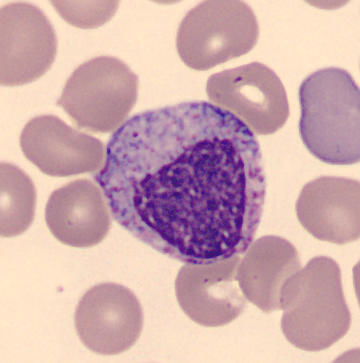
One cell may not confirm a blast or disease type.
Stained blood film.
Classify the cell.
Myelocyte.